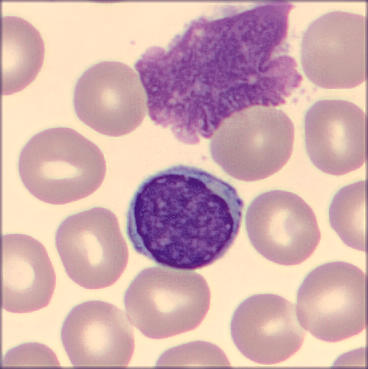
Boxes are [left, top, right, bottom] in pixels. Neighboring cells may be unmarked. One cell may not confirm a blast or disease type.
Microscope photo of a blood film.
Lysed cell: [107, 15, 296, 121]
Chronic lymphocytic leukemia cell: [125, 161, 244, 271]